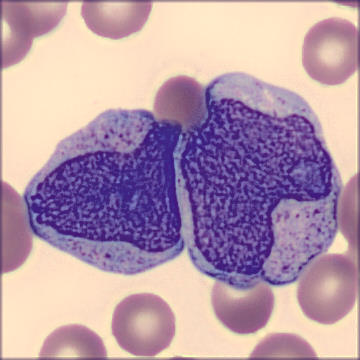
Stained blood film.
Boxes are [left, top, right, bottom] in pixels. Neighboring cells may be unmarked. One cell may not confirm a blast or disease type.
[22, 104, 189, 279]: acute promyelocytic leukemia (AML-M3) cell
[177, 68, 343, 293]: acute promyelocytic leukemia (AML-M3) cell